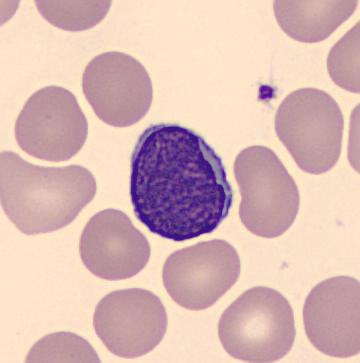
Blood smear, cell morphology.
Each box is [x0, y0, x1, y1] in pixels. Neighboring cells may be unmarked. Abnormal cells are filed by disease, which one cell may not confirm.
Sézary cell: [126, 121, 233, 243]